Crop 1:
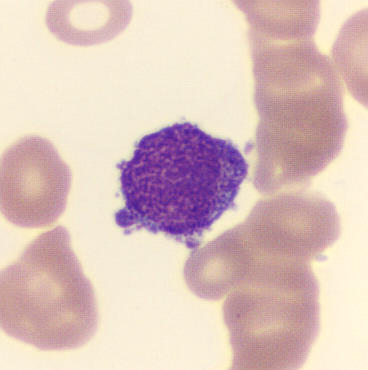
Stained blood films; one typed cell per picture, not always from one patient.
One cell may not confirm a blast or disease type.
Acute promyelocytic leukemia (AML-M3) cell.
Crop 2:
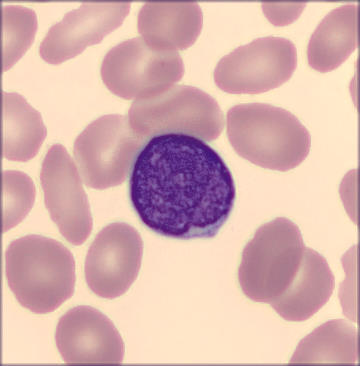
Lymphoblast.
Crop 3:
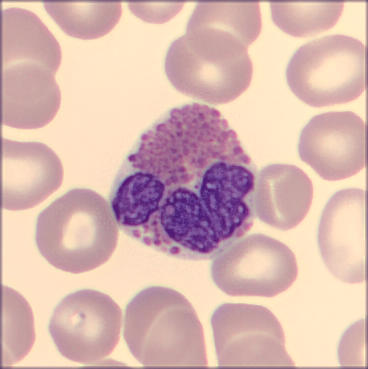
Eosinophil.
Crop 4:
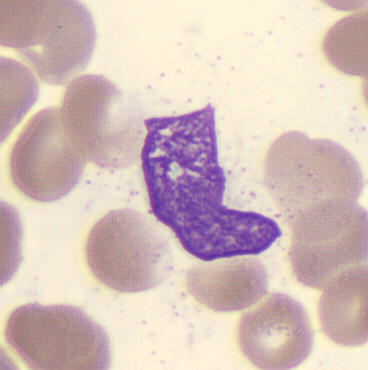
Lysed cell.